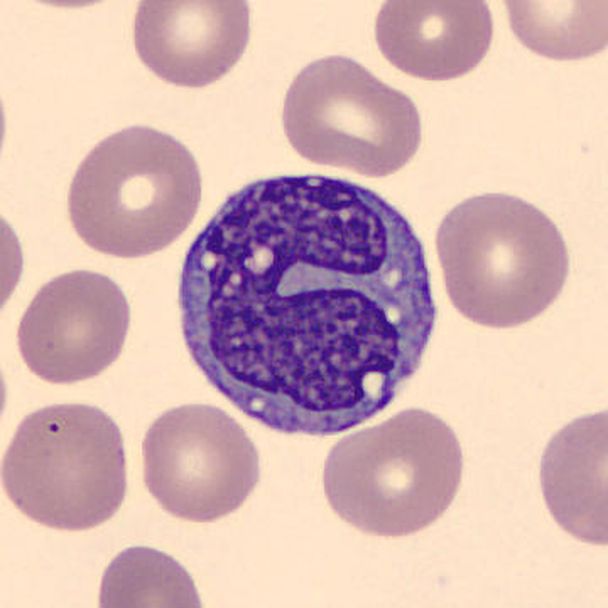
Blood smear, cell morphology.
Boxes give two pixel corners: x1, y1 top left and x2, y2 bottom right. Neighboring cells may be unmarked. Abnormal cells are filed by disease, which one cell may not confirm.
Monocyte: x1=176 y1=171 x2=439 y2=440